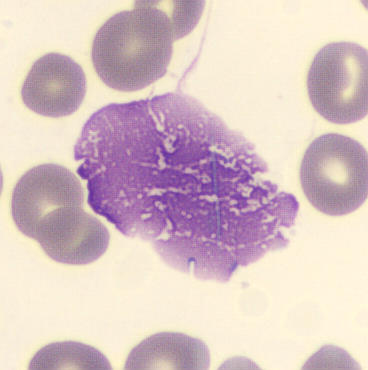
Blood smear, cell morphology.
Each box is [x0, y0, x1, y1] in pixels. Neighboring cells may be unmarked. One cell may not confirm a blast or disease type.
Lysed cell: [76, 89, 297, 286]